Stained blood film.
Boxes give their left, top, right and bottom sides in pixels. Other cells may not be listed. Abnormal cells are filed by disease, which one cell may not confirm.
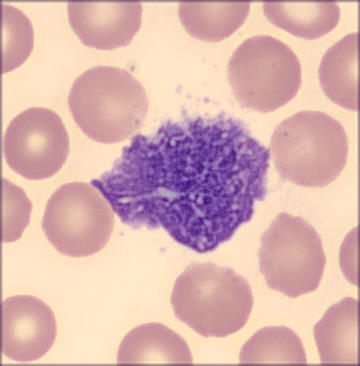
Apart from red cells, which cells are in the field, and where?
Lysed cell: left=93, top=107, right=271, bottom=256